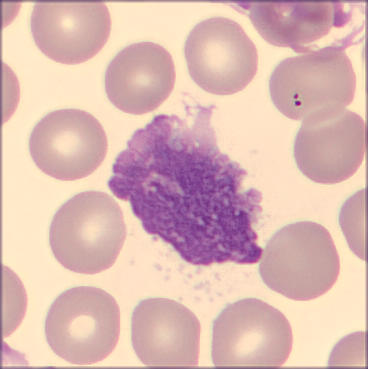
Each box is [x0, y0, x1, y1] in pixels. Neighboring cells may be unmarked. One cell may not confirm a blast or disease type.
Blood smear, cell morphology.
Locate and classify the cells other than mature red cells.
Lysed cell: [106, 115, 261, 269]